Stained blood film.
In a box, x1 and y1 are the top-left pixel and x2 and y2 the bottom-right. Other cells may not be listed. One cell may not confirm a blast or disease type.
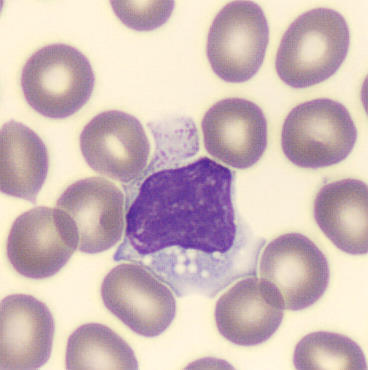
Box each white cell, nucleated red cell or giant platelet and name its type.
Large granular lymphocyte: x1=121 y1=143 x2=249 y2=295